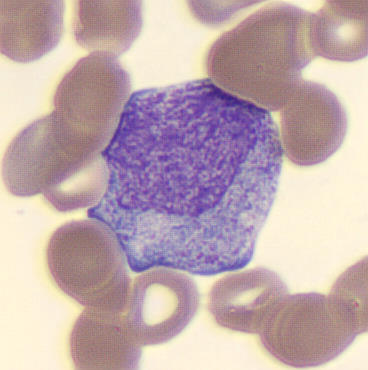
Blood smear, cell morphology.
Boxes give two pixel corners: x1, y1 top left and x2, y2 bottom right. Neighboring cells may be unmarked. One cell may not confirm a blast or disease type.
Promyelocyte: x1=86 y1=76 x2=287 y2=278